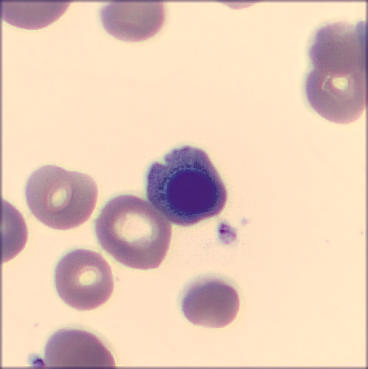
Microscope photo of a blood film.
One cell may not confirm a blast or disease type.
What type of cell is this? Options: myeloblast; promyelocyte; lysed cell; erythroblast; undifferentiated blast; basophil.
This is an erythroblast.